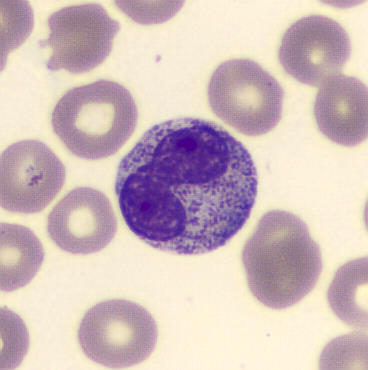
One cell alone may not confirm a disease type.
Microscope photo of a blood film.
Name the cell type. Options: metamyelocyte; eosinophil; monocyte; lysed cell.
Metamyelocyte.